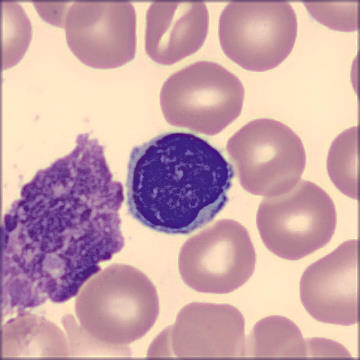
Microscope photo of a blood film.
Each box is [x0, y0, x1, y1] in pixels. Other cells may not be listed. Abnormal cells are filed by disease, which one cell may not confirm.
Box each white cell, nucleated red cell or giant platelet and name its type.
Lysed cell: [0, 130, 113, 305]
Chronic lymphocytic leukemia cell: [126, 131, 234, 236]